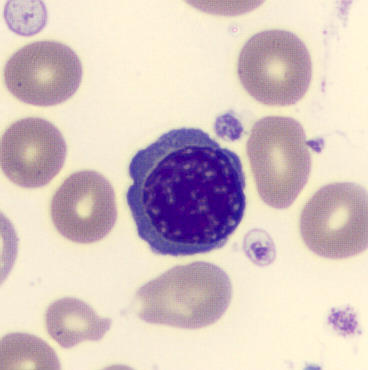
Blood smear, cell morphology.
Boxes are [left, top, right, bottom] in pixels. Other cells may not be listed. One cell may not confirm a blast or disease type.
Erythroblast: [124, 124, 248, 260]